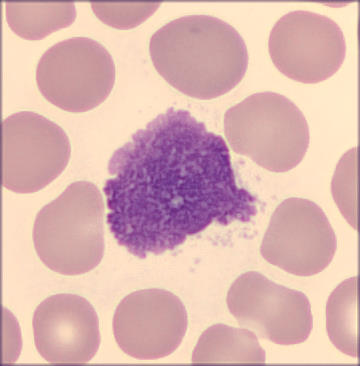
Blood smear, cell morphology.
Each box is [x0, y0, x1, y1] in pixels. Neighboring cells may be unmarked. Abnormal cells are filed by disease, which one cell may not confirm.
[101, 109, 251, 257]: lysed cell